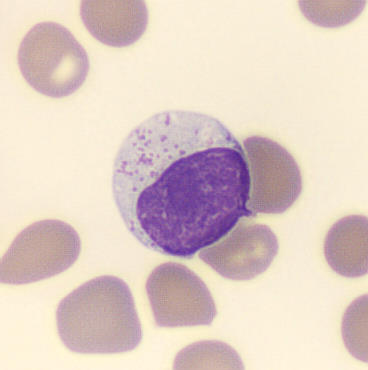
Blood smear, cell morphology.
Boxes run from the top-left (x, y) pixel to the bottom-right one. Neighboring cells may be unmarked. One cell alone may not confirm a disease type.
Large granular lymphocyte: (108, 108) to (252, 260)